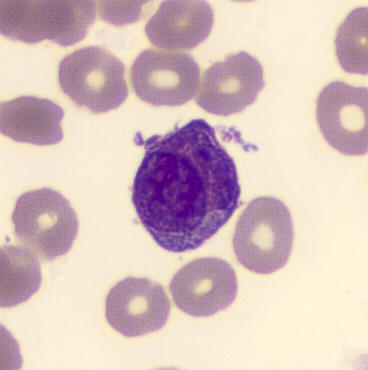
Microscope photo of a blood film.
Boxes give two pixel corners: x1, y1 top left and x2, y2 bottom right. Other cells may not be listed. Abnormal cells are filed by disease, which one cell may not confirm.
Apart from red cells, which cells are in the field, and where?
Acute promyelocytic leukemia (AML-M3) cell: x1=128 y1=117 x2=244 y2=255